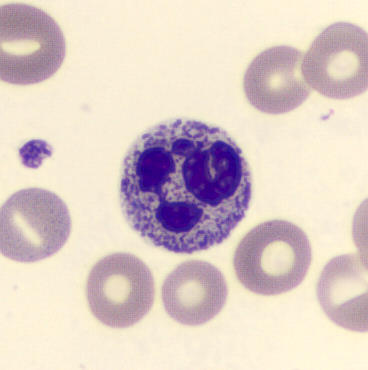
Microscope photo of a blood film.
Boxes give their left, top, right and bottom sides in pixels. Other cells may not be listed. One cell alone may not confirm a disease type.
left=116, top=115, right=256, bottom=257: neutrophil